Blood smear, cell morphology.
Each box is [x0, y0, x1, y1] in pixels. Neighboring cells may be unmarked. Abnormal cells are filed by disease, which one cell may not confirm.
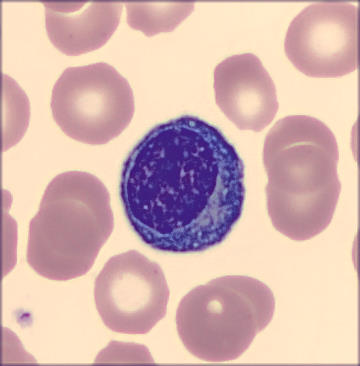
Hyperbasophilic/activated lymphocyte: [118, 113, 249, 257]